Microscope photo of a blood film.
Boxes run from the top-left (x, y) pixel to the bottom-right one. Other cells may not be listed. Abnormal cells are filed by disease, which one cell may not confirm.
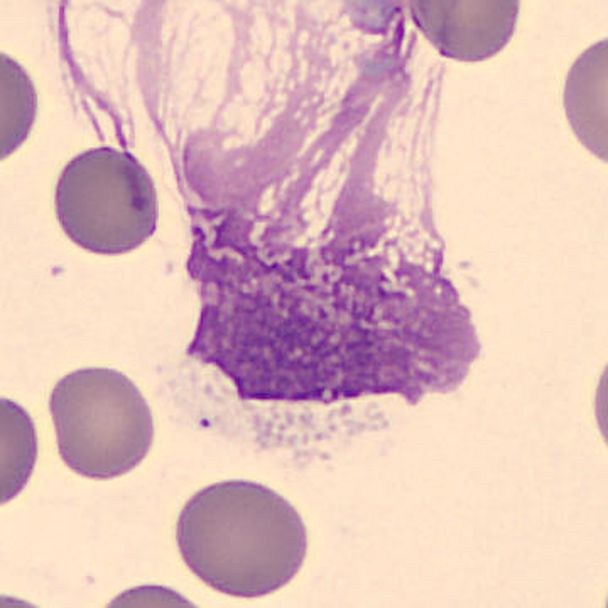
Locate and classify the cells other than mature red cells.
Lysed cell: (184, 8) to (475, 481)